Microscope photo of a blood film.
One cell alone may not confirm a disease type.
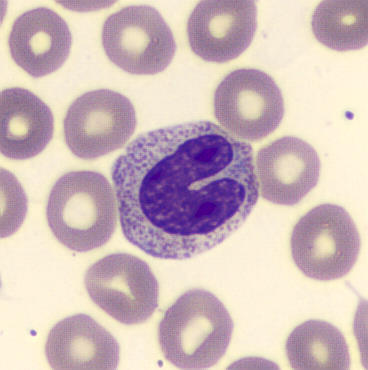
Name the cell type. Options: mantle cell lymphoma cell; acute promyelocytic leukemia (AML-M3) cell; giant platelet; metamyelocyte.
This is a metamyelocyte.